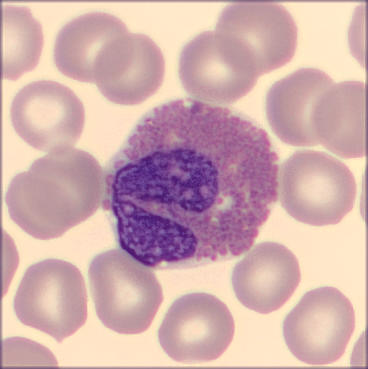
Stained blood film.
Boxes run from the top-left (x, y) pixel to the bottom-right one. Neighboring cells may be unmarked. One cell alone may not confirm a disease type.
Eosinophil: (103, 98) to (279, 271)